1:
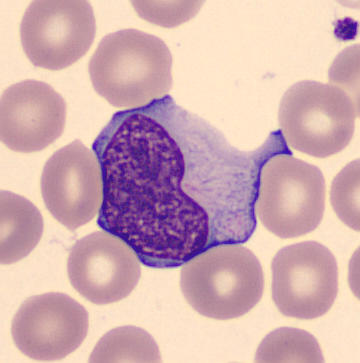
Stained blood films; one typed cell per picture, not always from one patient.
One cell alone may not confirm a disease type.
Hyperbasophilic/activated lymphocyte.
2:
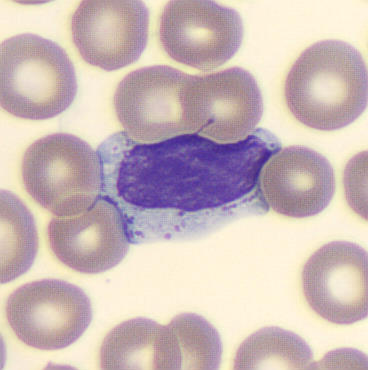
Large granular lymphocyte.
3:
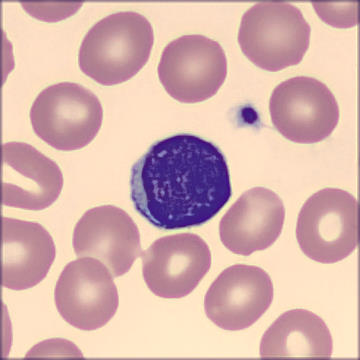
Chronic lymphocytic leukemia cell.